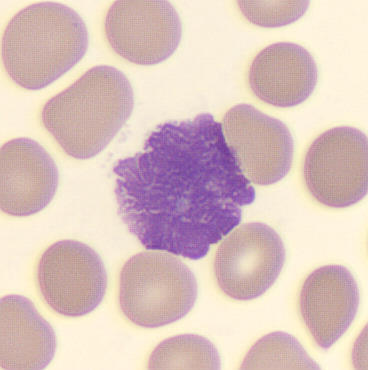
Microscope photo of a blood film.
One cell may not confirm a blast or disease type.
Classified as a lysed cell.